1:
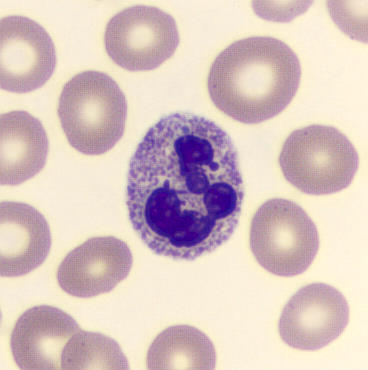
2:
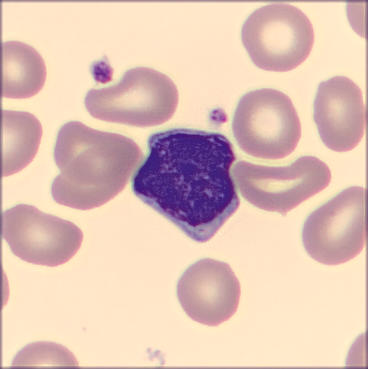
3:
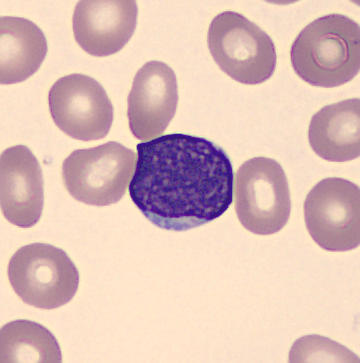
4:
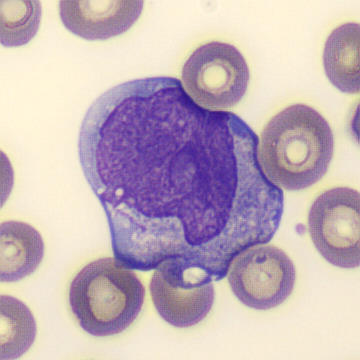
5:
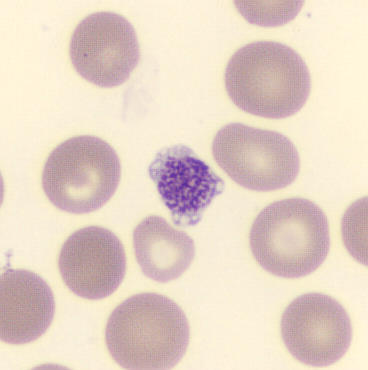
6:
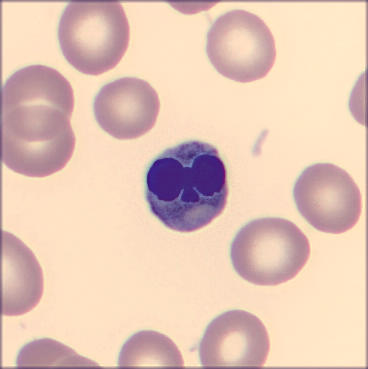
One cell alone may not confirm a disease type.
Cells from blood smears; they may come from different patients.
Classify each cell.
1: neutrophil
2: chronic lymphocytic leukemia cell
3: lymphoblast
4: acute promyelocytic leukemia (AML-M3) cell
5: giant platelet
6: erythroblast